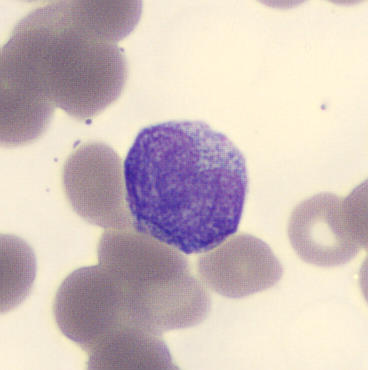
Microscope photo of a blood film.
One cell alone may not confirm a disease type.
This is a monoblast.